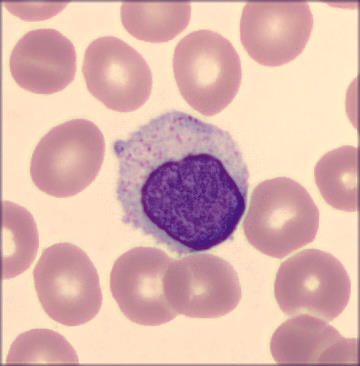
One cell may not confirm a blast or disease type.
Stained blood film.
Large granular lymphocyte.